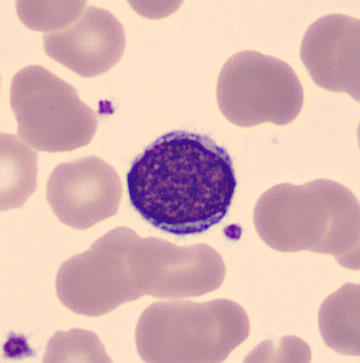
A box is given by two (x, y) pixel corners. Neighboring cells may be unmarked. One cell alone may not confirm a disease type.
Microscope photo of a blood film.
Marginal zone lymphoma cell: (125, 128)-(237, 236)